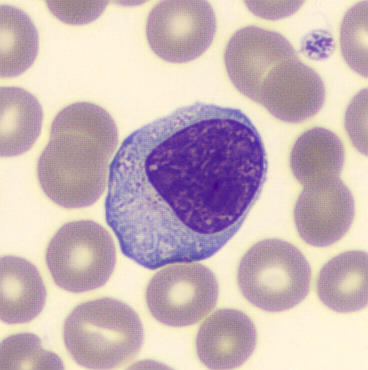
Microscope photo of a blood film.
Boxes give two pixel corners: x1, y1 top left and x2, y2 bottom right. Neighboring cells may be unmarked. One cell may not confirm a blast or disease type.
Hyperbasophilic/activated lymphocyte: x1=103 y1=99 x2=270 y2=270